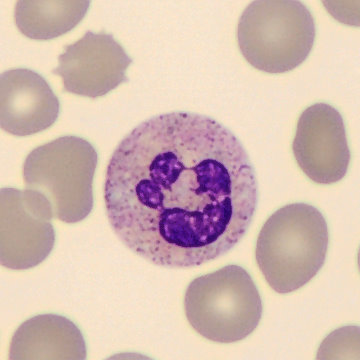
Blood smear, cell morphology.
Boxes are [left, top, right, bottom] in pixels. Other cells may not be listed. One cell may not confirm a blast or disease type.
Neutrophil: [101, 109, 261, 270]